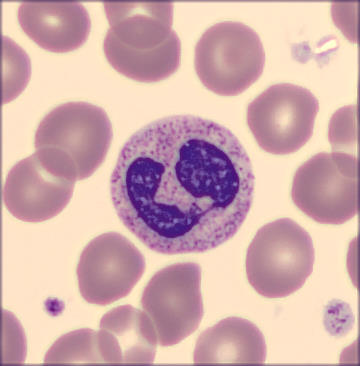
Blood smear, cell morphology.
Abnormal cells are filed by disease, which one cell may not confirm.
Cell type: neutrophil.